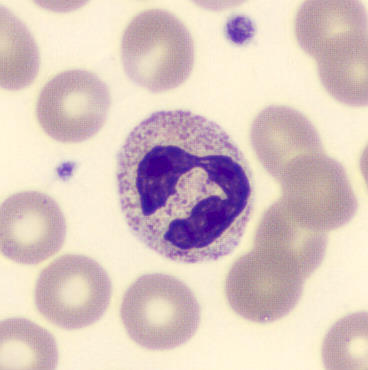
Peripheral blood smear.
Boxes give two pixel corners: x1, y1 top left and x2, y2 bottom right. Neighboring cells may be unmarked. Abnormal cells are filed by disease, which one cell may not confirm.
x1=114 y1=108 x2=256 y2=266: neutrophil